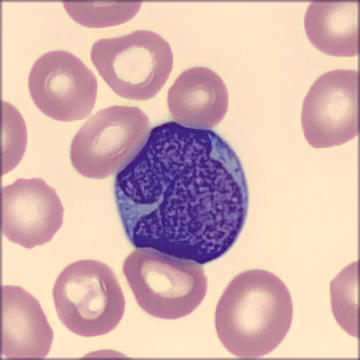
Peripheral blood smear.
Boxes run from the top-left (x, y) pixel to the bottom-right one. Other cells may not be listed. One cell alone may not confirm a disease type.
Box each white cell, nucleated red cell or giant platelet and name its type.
Undifferentiated blast: (112, 118) to (251, 266)